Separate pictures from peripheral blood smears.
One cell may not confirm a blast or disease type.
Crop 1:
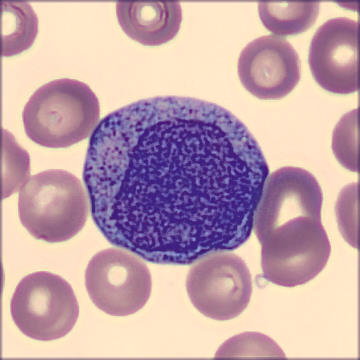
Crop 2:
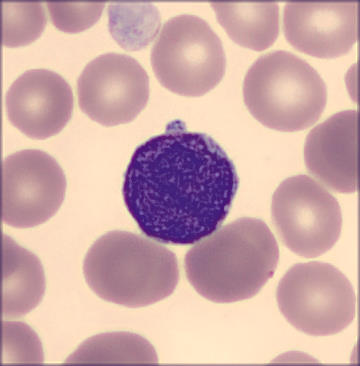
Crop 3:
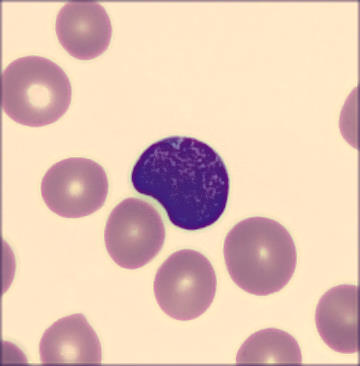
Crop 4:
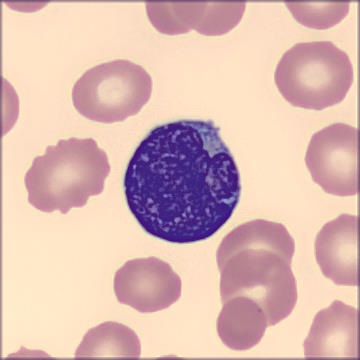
Crop 1: acute promyelocytic leukemia (AML-M3) cell
Crop 2: acute promyelocytic leukemia (AML-M3) cell
Crop 3: follicular lymphoma cell
Crop 4: undifferentiated blast